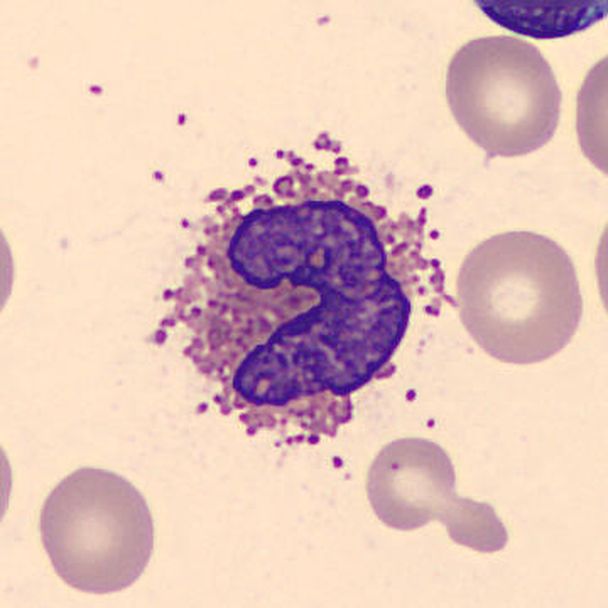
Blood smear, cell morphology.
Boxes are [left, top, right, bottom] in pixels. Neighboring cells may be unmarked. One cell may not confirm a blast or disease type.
Eosinophil: [161, 138, 428, 449]